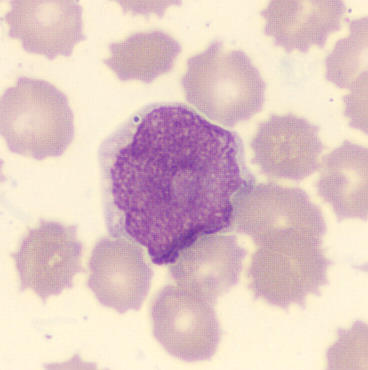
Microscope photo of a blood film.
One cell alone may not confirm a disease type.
Undifferentiated blast.